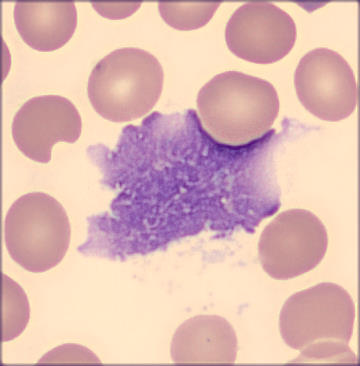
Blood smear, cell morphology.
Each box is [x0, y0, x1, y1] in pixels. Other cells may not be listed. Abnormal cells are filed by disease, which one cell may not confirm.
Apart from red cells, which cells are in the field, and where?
Lysed cell: [81, 109, 277, 268]